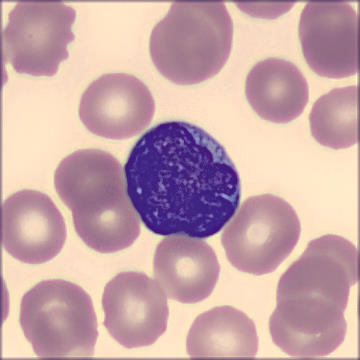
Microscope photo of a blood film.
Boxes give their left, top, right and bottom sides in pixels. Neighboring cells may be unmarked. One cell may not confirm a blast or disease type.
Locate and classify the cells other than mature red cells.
Undifferentiated blast: left=123, top=118, right=243, bottom=239